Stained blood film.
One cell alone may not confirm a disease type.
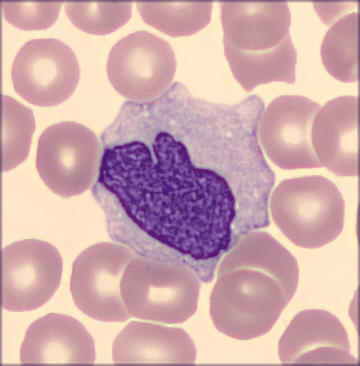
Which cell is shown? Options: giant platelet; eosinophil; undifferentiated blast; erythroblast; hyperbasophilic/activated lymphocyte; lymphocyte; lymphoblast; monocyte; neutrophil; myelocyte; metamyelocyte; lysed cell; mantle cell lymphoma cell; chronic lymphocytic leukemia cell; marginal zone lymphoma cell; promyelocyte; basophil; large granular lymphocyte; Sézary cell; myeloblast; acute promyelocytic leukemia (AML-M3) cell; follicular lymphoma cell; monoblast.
Monocyte.